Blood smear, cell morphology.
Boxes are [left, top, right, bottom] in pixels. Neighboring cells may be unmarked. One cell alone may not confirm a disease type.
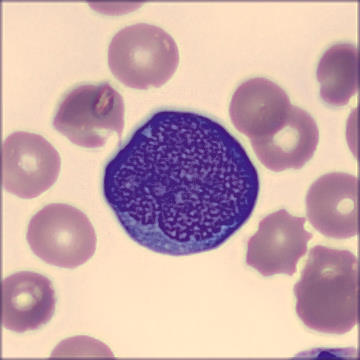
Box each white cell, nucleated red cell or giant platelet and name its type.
Undifferentiated blast: [100, 106, 261, 257]
Undifferentiated blast: [265, 345, 357, 359]